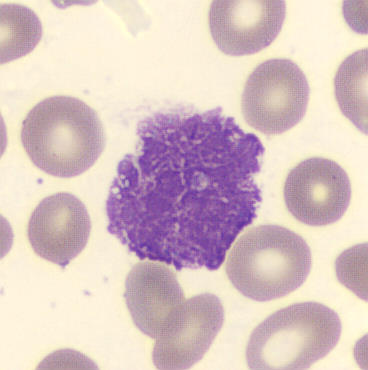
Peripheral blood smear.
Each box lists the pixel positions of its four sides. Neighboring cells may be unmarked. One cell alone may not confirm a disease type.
left=102, top=102, right=266, bottom=272: lysed cell